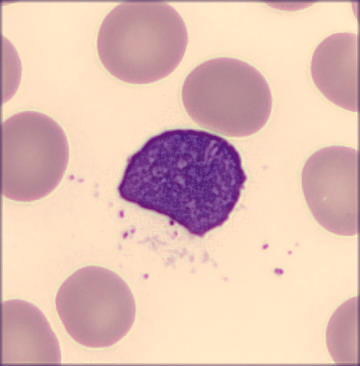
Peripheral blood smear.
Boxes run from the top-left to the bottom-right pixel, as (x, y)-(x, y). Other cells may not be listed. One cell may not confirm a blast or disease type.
Lysed cell: (119, 125)-(245, 236)